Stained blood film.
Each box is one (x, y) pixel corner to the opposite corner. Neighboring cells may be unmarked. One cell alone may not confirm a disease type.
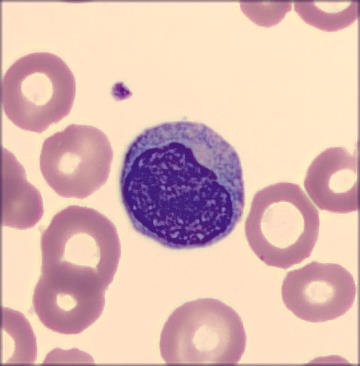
Monocyte: (117, 118) to (247, 252)